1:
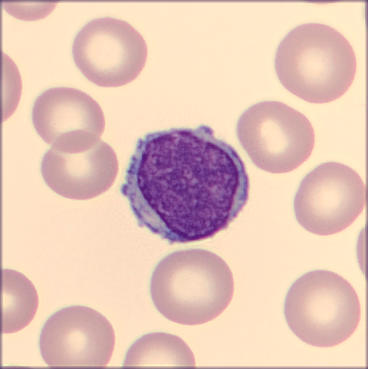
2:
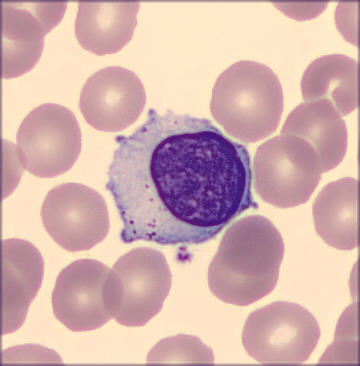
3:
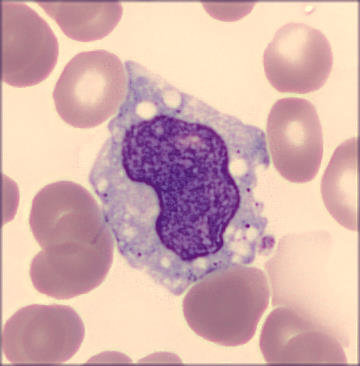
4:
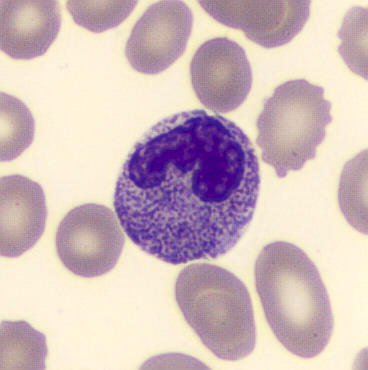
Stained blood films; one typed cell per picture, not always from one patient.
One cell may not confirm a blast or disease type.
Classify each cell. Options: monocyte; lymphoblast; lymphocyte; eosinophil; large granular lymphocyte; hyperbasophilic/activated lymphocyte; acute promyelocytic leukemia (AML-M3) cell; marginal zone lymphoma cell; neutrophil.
1: marginal zone lymphoma cell
2: large granular lymphocyte
3: monocyte
4: neutrophil